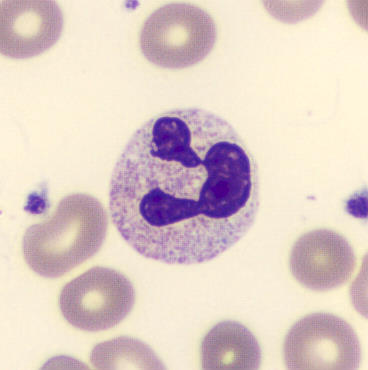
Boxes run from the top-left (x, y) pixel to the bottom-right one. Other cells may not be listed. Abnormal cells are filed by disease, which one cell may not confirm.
Blood smear, cell morphology.
Neutrophil: (106, 106) to (260, 267)